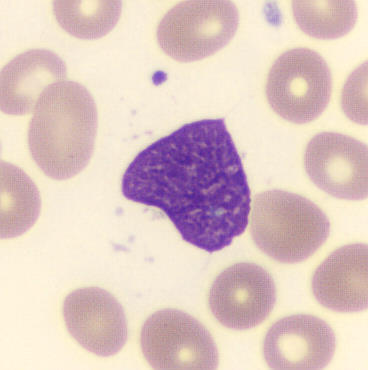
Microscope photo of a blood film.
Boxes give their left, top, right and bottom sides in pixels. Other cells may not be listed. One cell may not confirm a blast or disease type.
left=121, top=115, right=255, bottom=253: mantle cell lymphoma cell